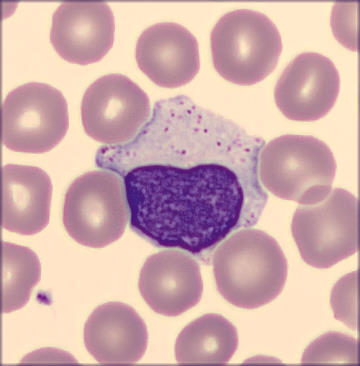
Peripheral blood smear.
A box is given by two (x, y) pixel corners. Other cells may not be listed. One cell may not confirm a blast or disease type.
Large granular lymphocyte: (96, 95)-(270, 265)